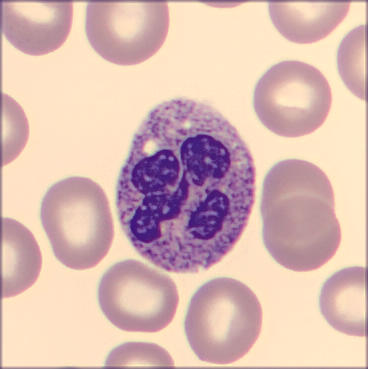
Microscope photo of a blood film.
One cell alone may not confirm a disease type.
Neutrophil.